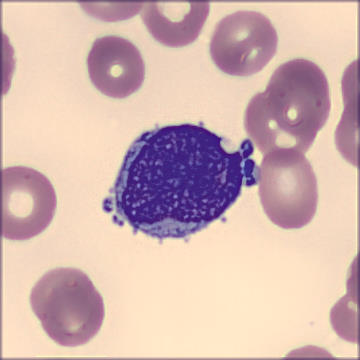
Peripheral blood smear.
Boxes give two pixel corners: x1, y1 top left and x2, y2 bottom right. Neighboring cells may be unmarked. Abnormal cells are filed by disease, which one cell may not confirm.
x1=104 y1=119 x2=243 y2=242: undifferentiated blast